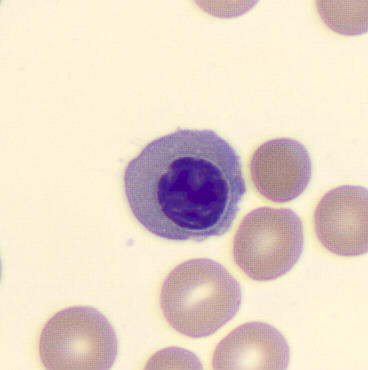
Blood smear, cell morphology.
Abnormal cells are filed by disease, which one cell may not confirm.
Classified as an erythroblast.